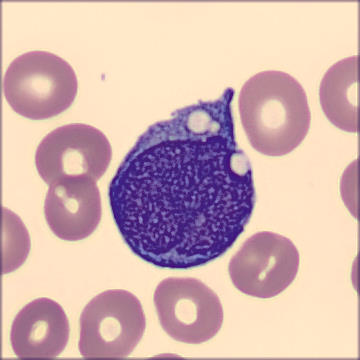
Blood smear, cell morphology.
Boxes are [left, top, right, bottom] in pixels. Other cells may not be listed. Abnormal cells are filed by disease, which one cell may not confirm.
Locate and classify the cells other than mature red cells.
Acute promyelocytic leukemia (AML-M3) cell: [106, 97, 257, 270]